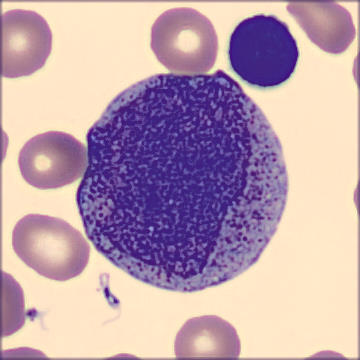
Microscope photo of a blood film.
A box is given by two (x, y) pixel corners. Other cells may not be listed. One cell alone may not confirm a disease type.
(78, 66)-(286, 293): acute promyelocytic leukemia (AML-M3) cell